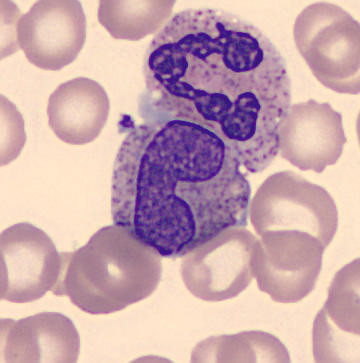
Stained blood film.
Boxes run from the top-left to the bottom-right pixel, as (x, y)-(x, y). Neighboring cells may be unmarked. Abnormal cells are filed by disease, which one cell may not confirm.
Metamyelocyte: (98, 99)-(272, 357)